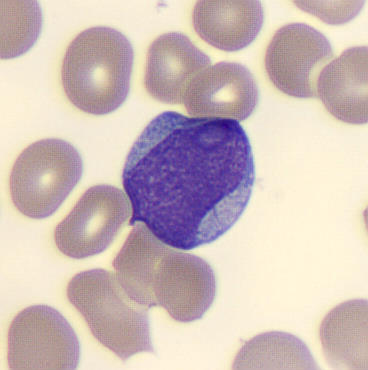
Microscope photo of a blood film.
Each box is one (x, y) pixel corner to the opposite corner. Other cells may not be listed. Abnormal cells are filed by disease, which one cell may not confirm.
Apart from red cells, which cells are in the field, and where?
Myeloblast: (118, 105) to (260, 251)